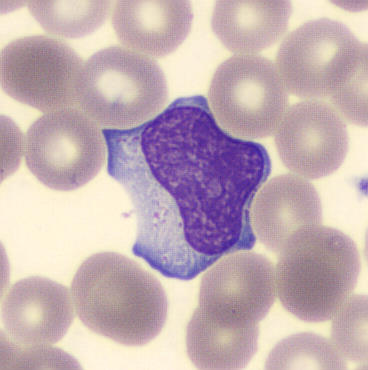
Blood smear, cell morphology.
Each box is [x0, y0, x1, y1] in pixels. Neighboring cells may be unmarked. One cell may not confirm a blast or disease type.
Hyperbasophilic/activated lymphocyte: [102, 91, 273, 282]